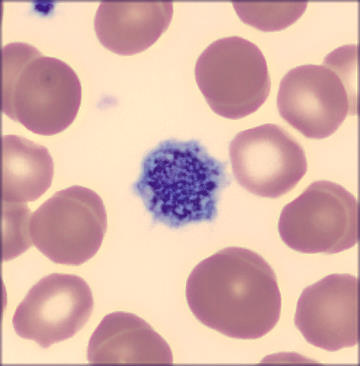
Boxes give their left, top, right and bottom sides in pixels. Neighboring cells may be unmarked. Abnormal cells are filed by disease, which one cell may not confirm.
Peripheral blood smear.
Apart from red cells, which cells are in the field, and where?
Giant platelet: left=131, top=134, right=225, bottom=230